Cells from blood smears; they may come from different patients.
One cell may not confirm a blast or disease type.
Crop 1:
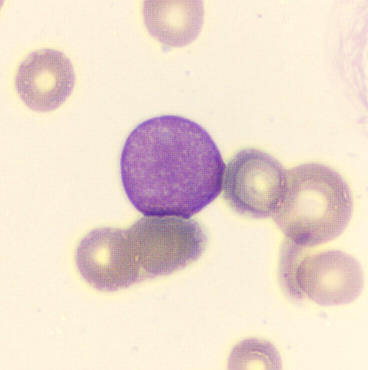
Lymphoblast.
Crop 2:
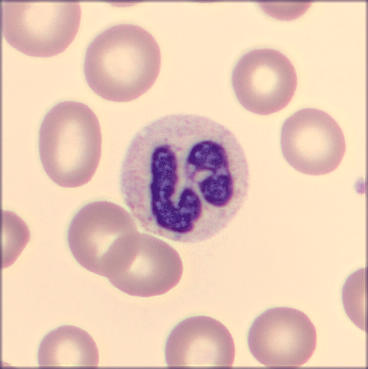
Neutrophil.
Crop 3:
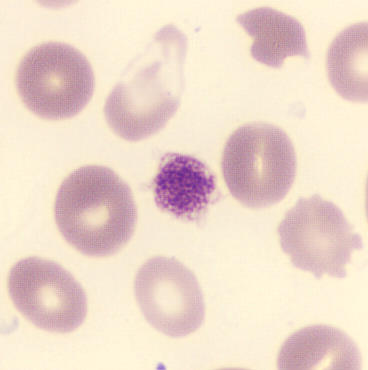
Giant platelet.
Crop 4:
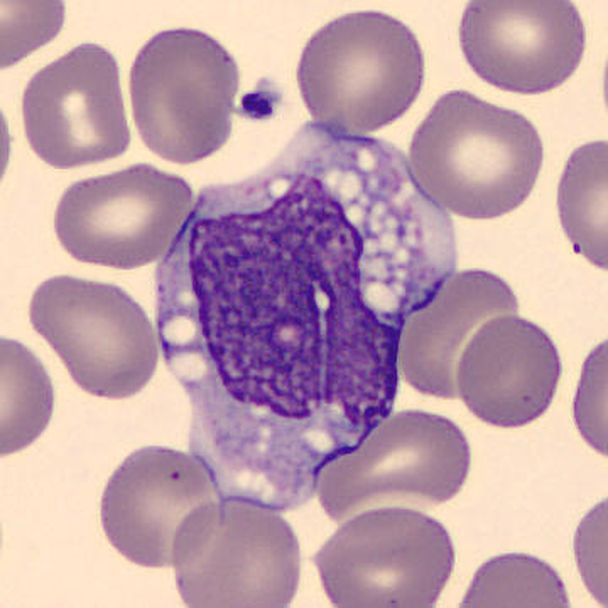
Monocyte.